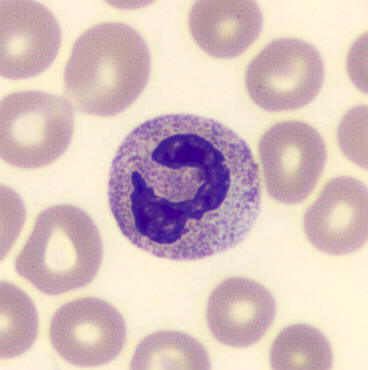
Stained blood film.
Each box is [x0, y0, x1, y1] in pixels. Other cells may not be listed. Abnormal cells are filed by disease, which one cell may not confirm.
Neutrophil: [105, 110, 263, 263]